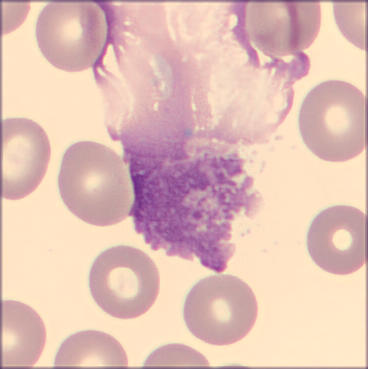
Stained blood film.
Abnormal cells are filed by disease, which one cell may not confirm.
Cell type: lysed cell.